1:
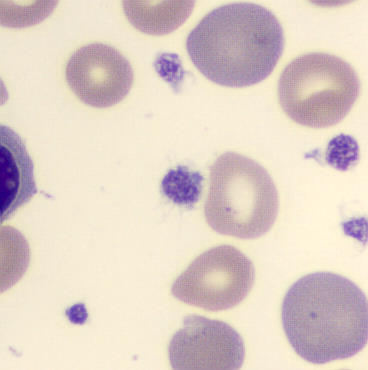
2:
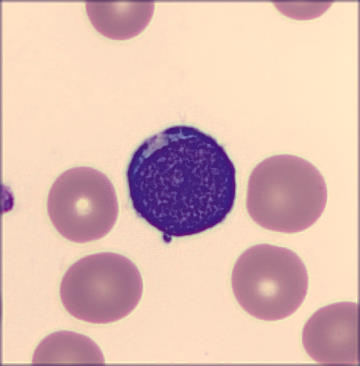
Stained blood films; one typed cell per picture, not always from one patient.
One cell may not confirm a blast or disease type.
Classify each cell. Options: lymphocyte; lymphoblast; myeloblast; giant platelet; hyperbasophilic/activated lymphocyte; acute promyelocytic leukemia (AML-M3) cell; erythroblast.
1: giant platelet
2: lymphoblast